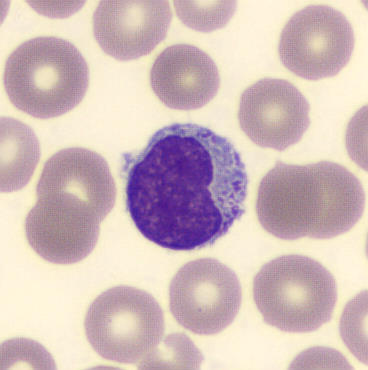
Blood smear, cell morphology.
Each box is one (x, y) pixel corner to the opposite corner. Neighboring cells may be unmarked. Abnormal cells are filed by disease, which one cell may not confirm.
(123, 119) to (250, 253): large granular lymphocyte